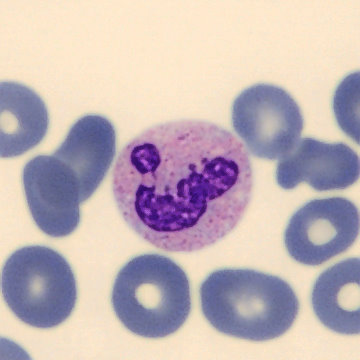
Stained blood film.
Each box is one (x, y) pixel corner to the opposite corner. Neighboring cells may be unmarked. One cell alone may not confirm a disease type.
(111, 117) to (255, 254): neutrophil